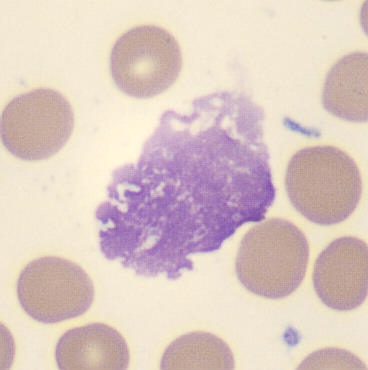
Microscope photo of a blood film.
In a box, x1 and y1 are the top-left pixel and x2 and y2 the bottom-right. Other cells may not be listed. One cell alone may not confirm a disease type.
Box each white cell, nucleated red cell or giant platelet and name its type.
Lysed cell: x1=94 y1=91 x2=275 y2=285